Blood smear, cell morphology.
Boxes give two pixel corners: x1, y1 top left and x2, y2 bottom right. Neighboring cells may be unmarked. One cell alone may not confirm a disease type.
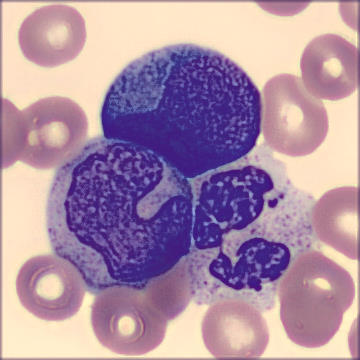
Myeloblast: x1=100 y1=42 x2=266 y2=169